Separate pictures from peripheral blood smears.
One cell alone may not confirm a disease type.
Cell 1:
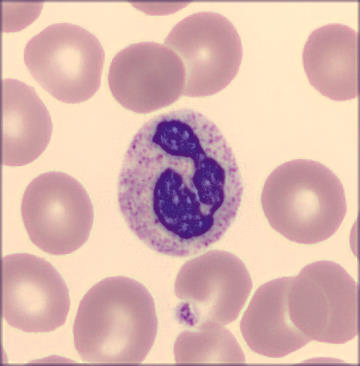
Neutrophil.
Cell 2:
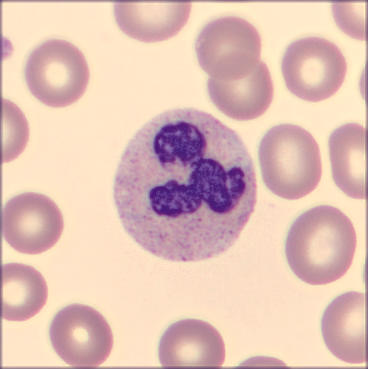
Neutrophil.
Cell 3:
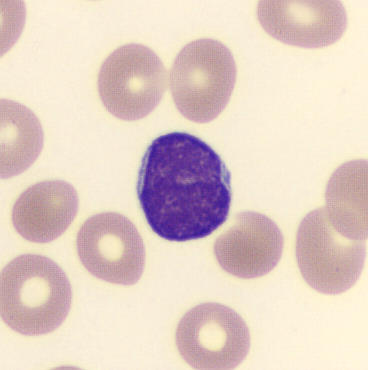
Mantle cell lymphoma cell.
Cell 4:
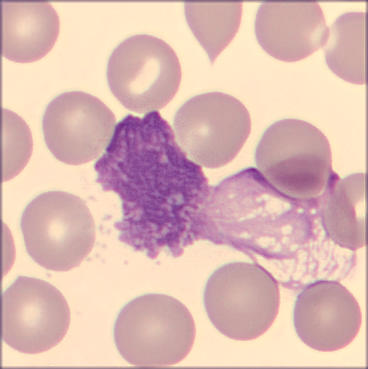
Lysed cell.